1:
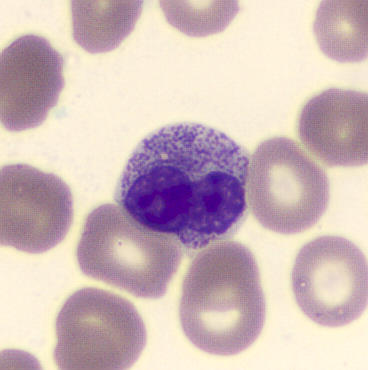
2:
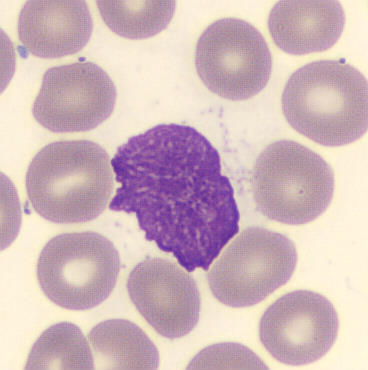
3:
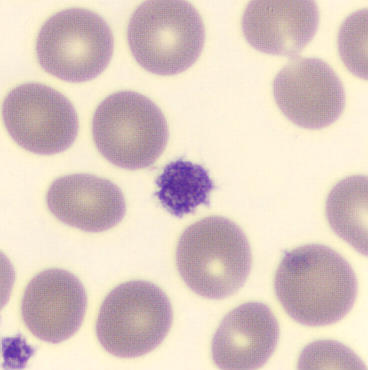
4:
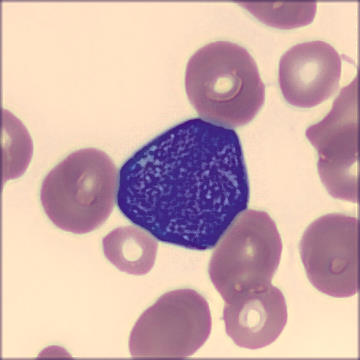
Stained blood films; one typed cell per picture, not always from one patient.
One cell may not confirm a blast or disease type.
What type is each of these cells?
1: metamyelocyte
2: lysed cell
3: giant platelet
4: undifferentiated blast